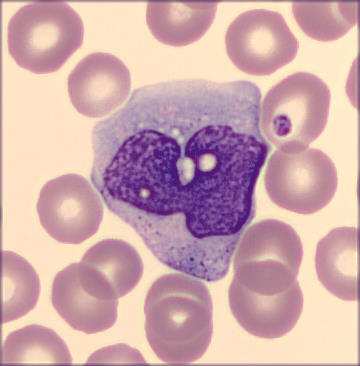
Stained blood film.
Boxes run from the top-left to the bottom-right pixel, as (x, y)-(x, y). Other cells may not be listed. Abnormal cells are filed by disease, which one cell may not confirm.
Monocyte: (89, 78)-(267, 283)